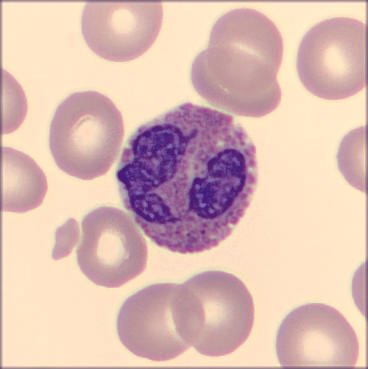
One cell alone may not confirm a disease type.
Blood smear, cell morphology.
Cell type: eosinophil.